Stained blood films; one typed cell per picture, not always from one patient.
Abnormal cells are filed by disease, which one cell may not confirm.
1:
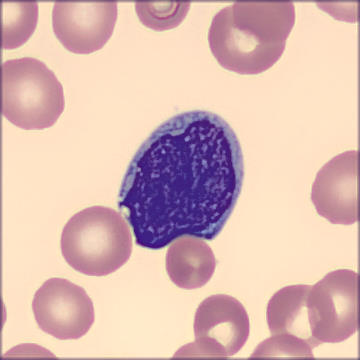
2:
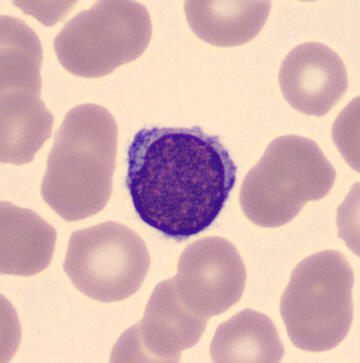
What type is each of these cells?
1: undifferentiated blast
2: marginal zone lymphoma cell